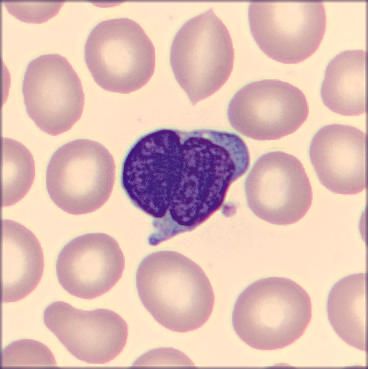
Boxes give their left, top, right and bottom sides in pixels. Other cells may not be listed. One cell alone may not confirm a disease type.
Stained blood film.
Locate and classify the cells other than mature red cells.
Sézary cell: left=120, top=123, right=248, bottom=244